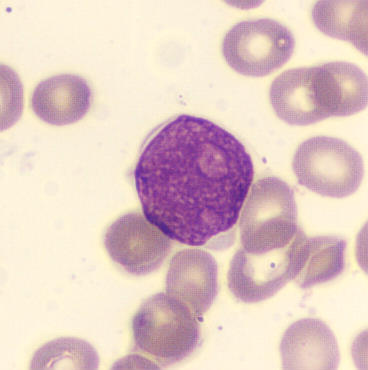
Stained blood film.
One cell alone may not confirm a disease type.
This is a lymphoblast.